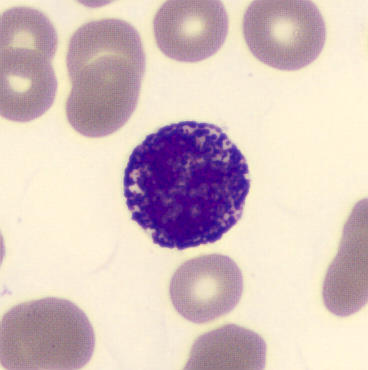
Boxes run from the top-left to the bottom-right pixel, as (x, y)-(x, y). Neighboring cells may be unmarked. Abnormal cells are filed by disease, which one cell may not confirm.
Blood smear, cell morphology.
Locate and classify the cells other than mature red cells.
Basophil: (121, 117)-(254, 252)